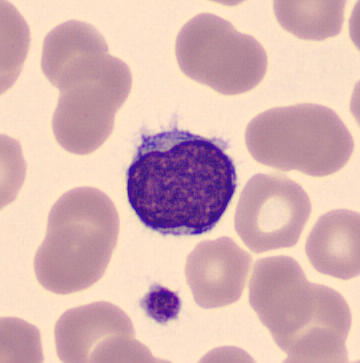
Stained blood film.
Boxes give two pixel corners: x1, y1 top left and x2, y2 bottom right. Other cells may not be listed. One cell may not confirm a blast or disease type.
x1=125 y1=125 x2=237 y2=237: marginal zone lymphoma cell